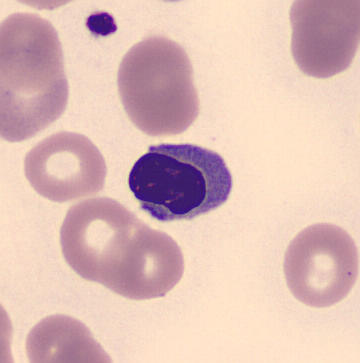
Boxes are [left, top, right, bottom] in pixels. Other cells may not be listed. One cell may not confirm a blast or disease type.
Peripheral blood smear.
Erythroblast: [128, 141, 234, 221]